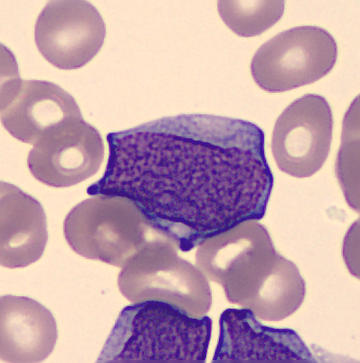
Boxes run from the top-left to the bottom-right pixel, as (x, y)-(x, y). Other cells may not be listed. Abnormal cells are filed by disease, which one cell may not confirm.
Blood smear, cell morphology.
(100, 114)-(271, 251): myeloblast